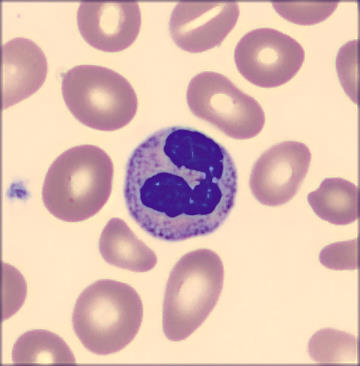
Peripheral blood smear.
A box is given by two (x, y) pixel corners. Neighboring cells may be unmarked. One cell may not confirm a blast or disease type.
(123, 124)-(238, 242): neutrophil